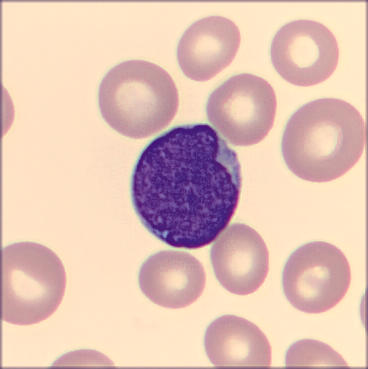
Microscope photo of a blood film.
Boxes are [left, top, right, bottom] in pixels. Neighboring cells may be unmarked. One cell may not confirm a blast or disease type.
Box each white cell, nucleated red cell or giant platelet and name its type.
Lymphoblast: [128, 121, 243, 249]